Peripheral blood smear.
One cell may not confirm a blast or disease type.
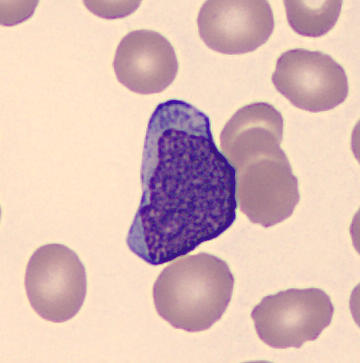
Myeloblast.